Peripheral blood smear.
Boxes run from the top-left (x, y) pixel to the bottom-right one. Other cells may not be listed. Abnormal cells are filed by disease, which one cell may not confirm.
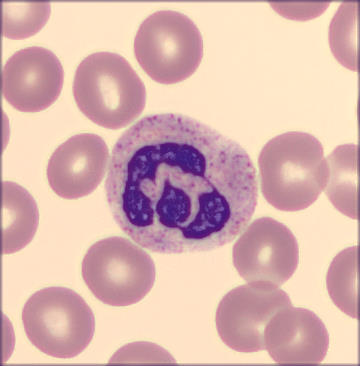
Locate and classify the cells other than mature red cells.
Neutrophil: (104, 112) to (257, 257)